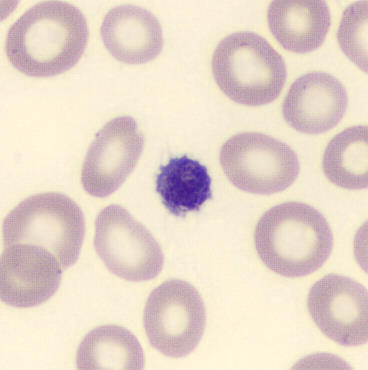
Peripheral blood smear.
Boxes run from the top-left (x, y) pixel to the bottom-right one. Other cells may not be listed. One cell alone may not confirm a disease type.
Giant platelet: (151, 154) to (215, 220)